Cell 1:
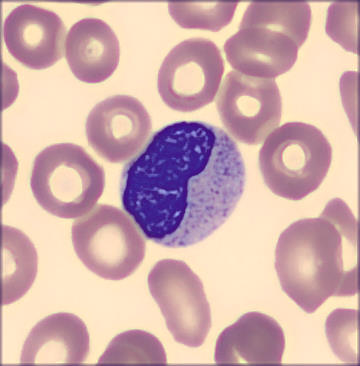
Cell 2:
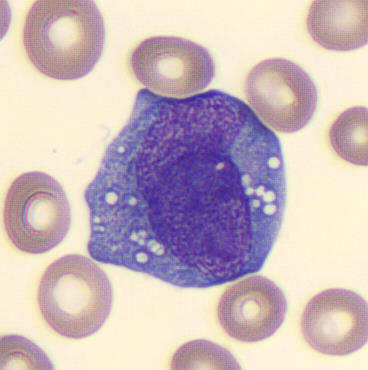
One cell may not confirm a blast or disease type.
Stained blood films; one typed cell per picture, not always from one patient.
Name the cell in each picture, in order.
Cell 1: metamyelocyte
Cell 2: monoblast